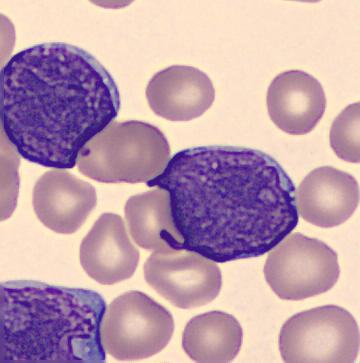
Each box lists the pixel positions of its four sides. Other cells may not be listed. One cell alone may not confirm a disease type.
Stained blood film.
3 cells are marked: lymphoblast (2) and monocyte (1).
left=0, top=40, right=119, bottom=170: lymphoblast
left=0, top=259, right=111, bottom=363: monocyte
left=151, top=141, right=298, bottom=263: lymphoblast